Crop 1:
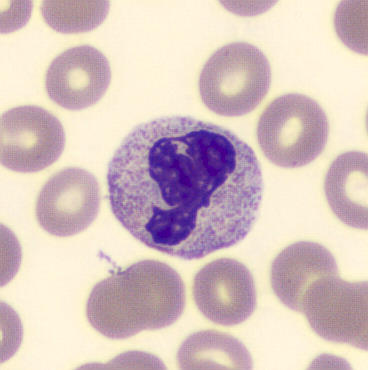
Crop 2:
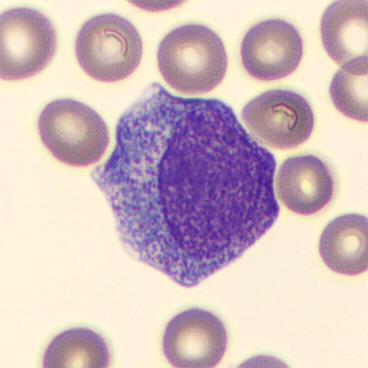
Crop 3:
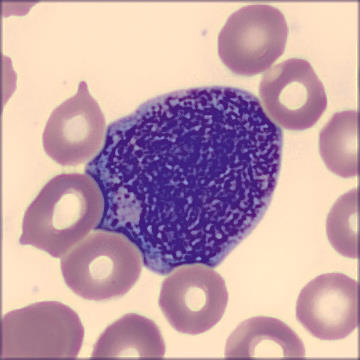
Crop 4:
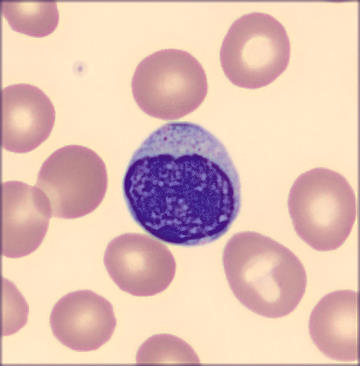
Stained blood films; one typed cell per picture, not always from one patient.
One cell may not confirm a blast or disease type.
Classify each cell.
Crop 1: neutrophil
Crop 2: promyelocyte
Crop 3: promyelocyte
Crop 4: lymphocyte